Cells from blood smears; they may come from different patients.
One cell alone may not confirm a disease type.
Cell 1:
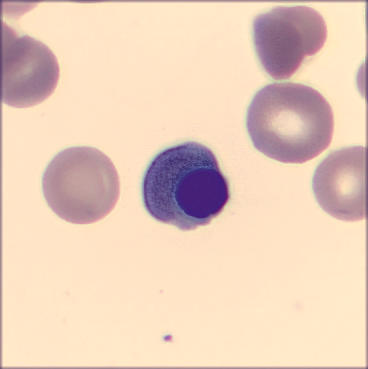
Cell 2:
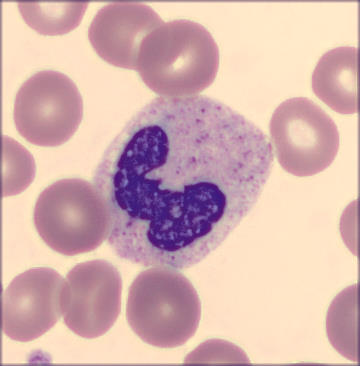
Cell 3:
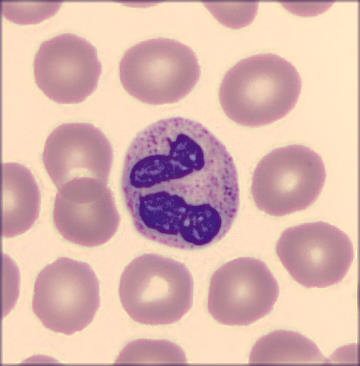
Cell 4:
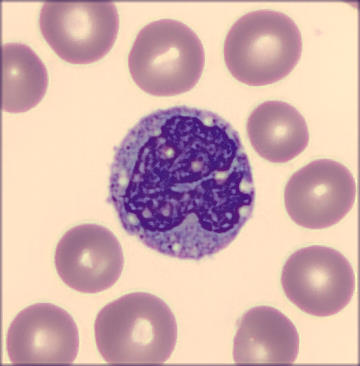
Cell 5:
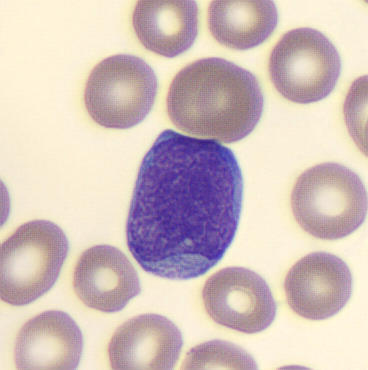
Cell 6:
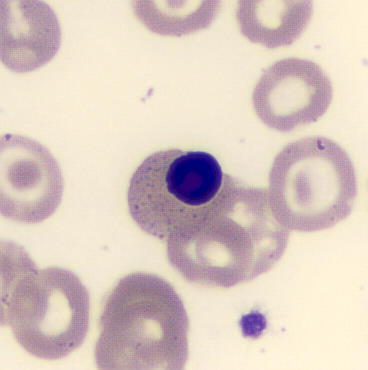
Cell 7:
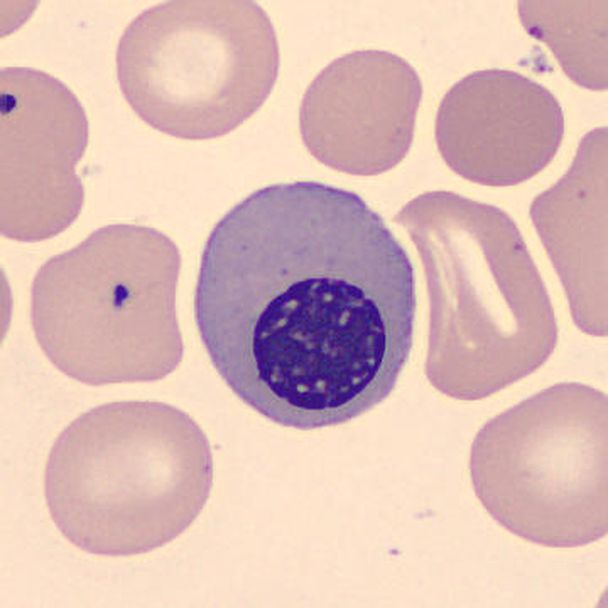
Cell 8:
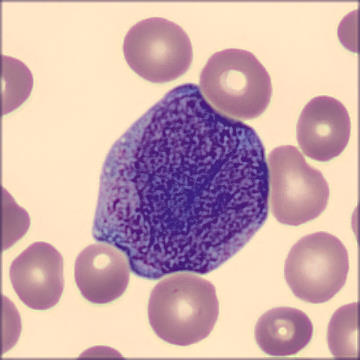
Cell 1: erythroblast
Cell 2: neutrophil
Cell 3: neutrophil
Cell 4: monocyte
Cell 5: myeloblast
Cell 6: erythroblast
Cell 7: erythroblast
Cell 8: acute promyelocytic leukemia (AML-M3) cell